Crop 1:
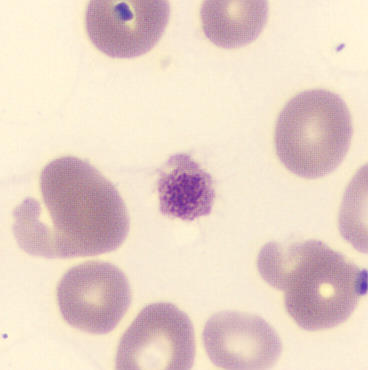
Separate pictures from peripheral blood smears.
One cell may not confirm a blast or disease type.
Giant platelet.
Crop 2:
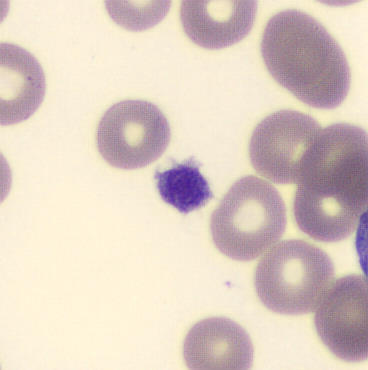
Giant platelet.
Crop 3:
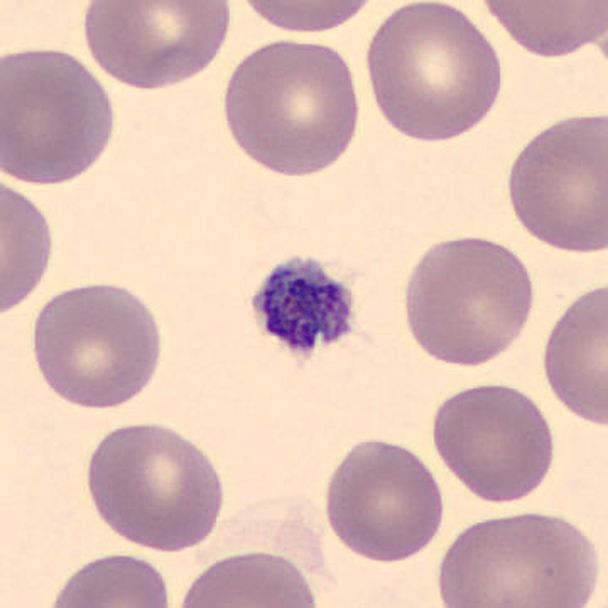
Giant platelet.
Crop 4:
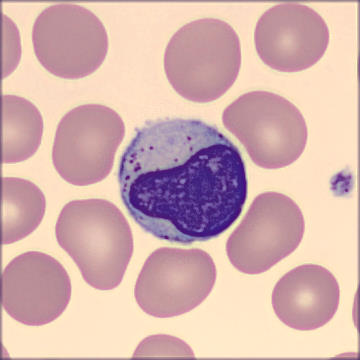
Large granular lymphocyte.
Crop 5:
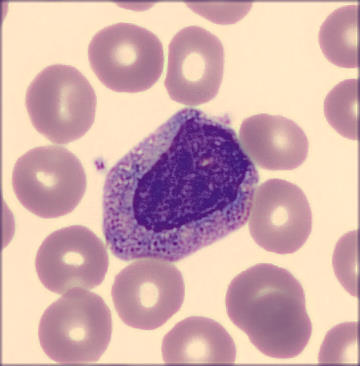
Myelocyte.
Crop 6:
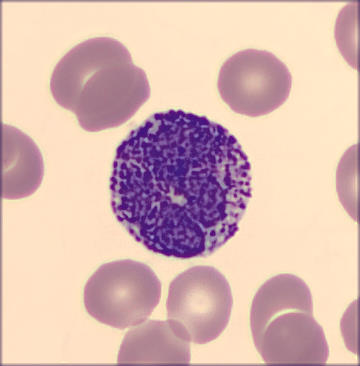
Basophil.